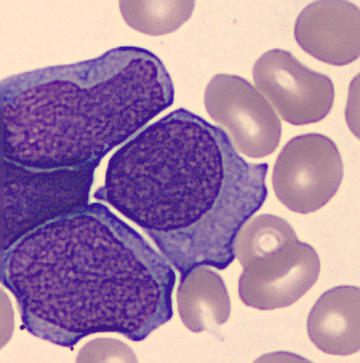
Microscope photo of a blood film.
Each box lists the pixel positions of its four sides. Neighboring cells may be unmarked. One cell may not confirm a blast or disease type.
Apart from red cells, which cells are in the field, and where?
Myeloblast: left=0, top=30, right=163, bottom=195
Myeloblast: left=2, top=201, right=176, bottom=351
Myeloblast: left=107, top=104, right=251, bottom=265
3 cells are marked: myeloblast (3).